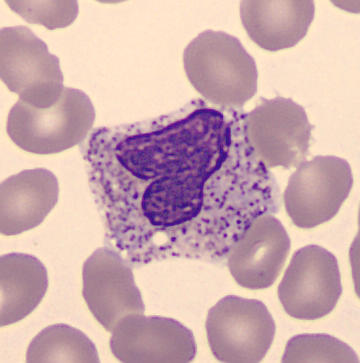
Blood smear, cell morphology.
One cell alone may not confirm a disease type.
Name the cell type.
Metamyelocyte.